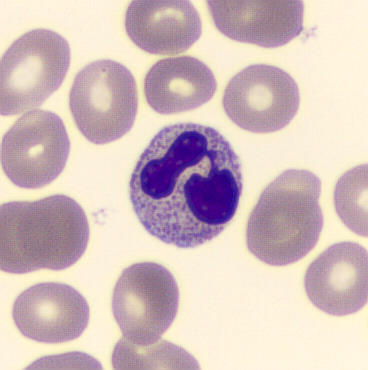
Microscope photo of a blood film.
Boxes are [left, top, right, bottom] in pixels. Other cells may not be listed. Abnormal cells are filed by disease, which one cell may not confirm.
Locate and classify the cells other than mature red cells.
Neutrophil: [127, 118, 244, 250]